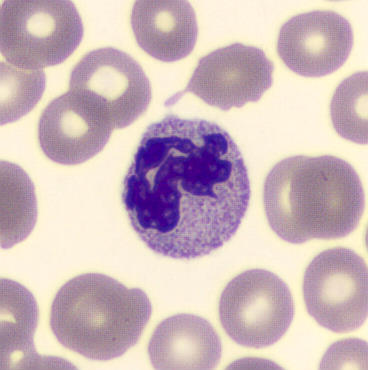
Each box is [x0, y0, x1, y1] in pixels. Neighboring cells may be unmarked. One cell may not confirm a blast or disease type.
Microscope photo of a blood film.
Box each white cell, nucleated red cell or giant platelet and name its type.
Neutrophil: [118, 114, 255, 263]